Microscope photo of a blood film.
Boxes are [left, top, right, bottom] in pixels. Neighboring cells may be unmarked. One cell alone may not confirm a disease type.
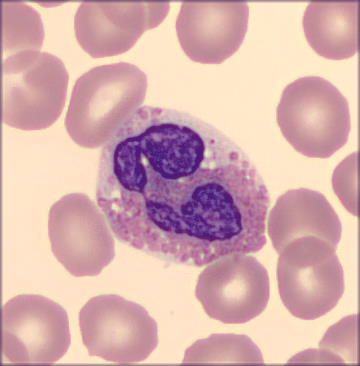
Eosinophil: [92, 104, 270, 268]